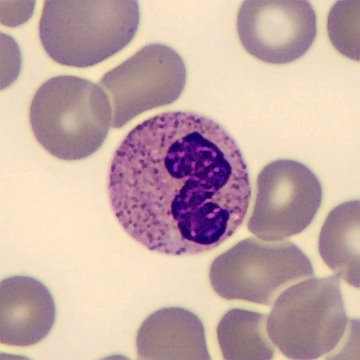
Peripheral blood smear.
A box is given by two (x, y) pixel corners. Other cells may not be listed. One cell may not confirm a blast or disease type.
Neutrophil: (104, 108)-(253, 258)